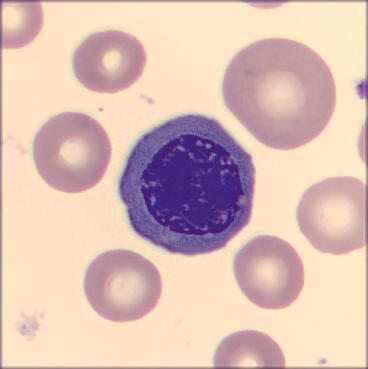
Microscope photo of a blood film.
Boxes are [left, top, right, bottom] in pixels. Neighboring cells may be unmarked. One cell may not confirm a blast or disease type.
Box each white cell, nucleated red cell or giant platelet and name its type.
Erythroblast: [116, 111, 258, 260]